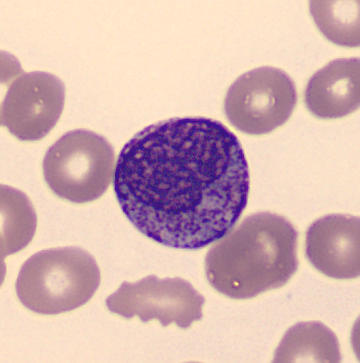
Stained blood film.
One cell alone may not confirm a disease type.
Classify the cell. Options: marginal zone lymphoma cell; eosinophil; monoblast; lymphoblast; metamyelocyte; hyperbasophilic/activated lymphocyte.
Metamyelocyte.